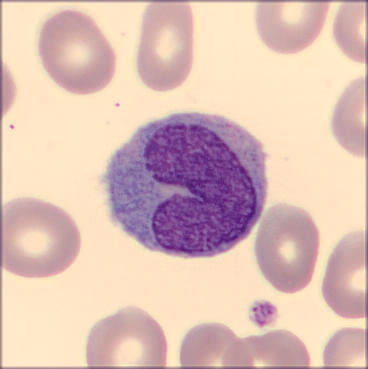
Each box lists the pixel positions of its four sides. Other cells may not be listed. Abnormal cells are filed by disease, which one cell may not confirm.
Stained blood film.
left=102, top=107, right=269, bottom=258: monocyte